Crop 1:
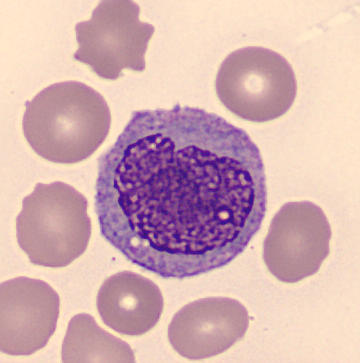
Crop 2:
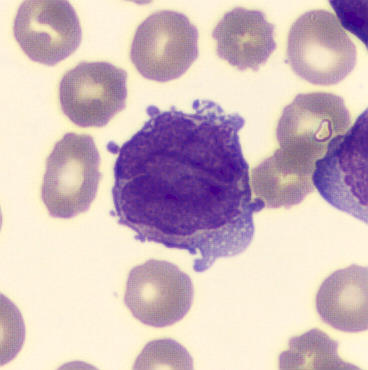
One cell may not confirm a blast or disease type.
Separate pictures from peripheral blood smears.
Crop 1: monoblast
Crop 2: acute promyelocytic leukemia (AML-M3) cell